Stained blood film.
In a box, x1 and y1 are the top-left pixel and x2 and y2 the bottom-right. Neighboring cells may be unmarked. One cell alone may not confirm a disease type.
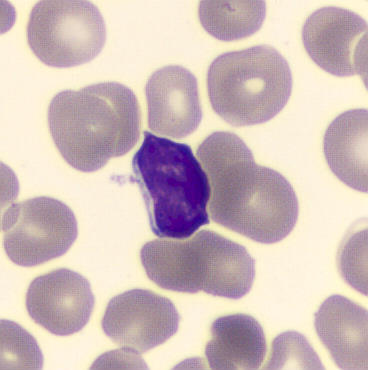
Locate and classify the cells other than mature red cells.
Chronic lymphocytic leukemia cell: x1=131 y1=129 x2=212 y2=239